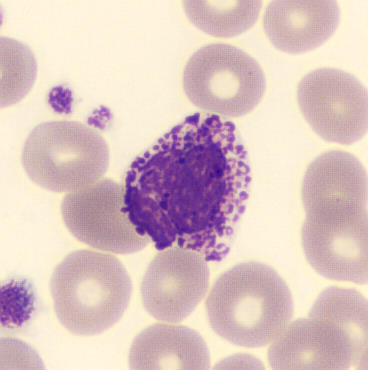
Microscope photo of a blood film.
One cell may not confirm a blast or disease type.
This is a basophil.